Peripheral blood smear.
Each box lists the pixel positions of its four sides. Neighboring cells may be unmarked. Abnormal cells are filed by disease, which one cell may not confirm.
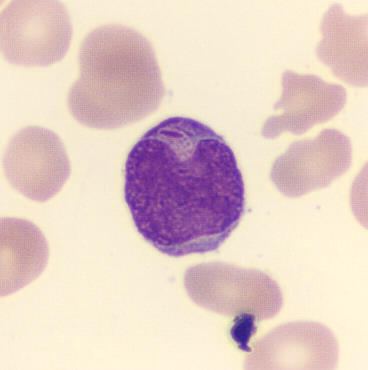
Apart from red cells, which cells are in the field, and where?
Acute promyelocytic leukemia (AML-M3) cell: left=121, top=115, right=249, bottom=260